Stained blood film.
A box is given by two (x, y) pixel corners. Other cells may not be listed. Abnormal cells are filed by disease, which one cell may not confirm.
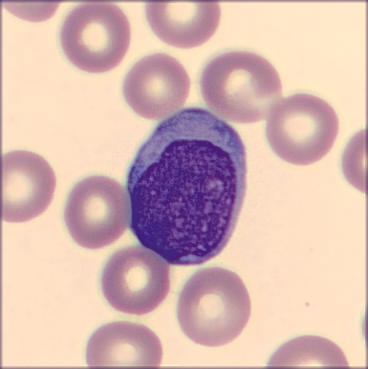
Myeloblast: (122, 108)-(249, 267)